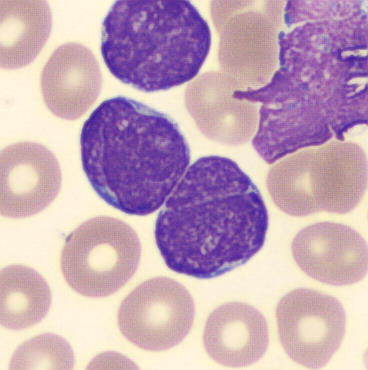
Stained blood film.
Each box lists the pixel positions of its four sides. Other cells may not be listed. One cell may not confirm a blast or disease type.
4 cells are marked: mantle cell lymphoma cell (3) and lysed cell (1).
Mantle cell lymphoma cell: left=77, top=95, right=191, bottom=217
Mantle cell lymphoma cell: left=98, top=0, right=211, bottom=92
Mantle cell lymphoma cell: left=152, top=153, right=271, bottom=280
Lysed cell: left=250, top=5, right=361, bottom=176